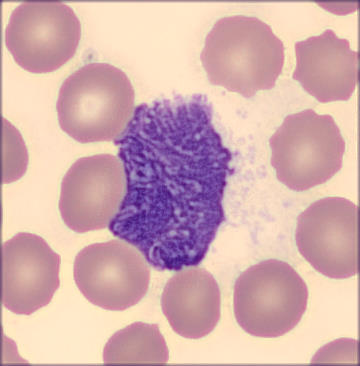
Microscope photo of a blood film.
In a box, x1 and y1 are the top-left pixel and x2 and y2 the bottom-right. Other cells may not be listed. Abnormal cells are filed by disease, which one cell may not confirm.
Lysed cell: x1=106 y1=90 x2=236 y2=274